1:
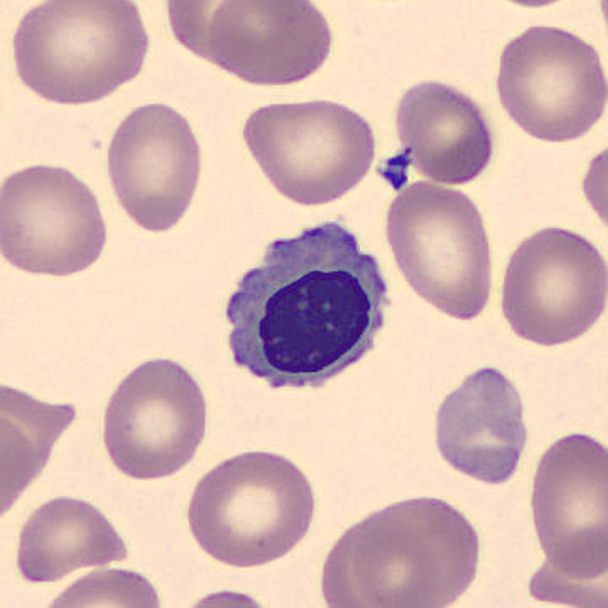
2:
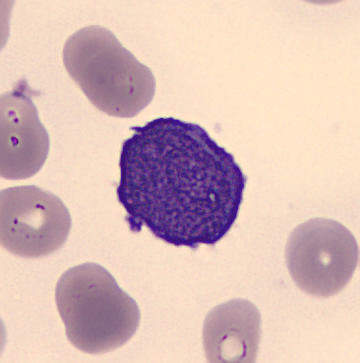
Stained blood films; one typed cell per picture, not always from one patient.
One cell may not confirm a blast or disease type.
1: erythroblast
2: acute promyelocytic leukemia (AML-M3) cell